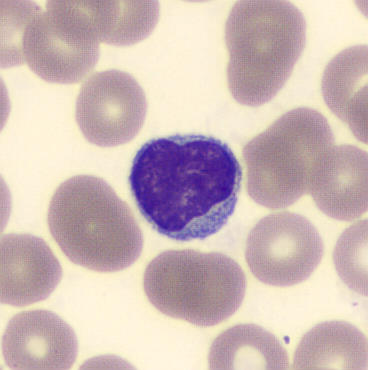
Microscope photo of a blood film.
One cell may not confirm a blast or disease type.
Cell type: lymphocyte.